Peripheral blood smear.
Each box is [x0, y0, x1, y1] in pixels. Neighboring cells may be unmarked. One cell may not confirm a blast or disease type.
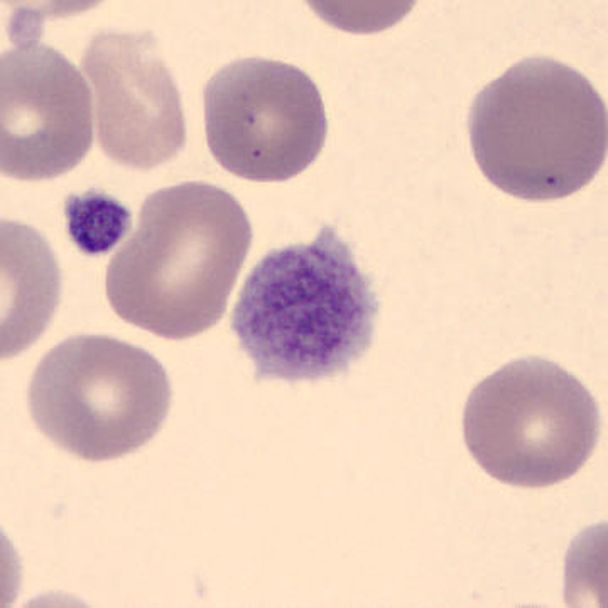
[232, 231, 378, 384]: giant platelet